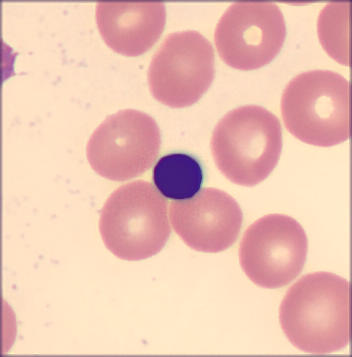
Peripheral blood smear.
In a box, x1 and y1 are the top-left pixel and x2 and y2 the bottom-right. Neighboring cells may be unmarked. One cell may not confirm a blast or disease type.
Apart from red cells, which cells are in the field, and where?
Erythroblast: x1=151 y1=152 x2=206 y2=199